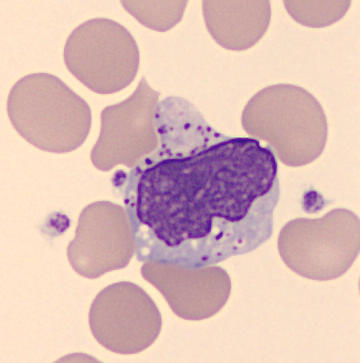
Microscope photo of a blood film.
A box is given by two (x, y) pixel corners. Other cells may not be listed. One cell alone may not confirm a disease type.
Large granular lymphocyte: (126, 122)-(280, 270)